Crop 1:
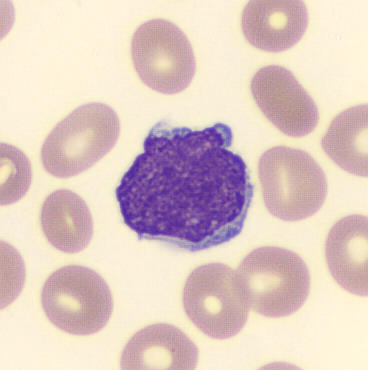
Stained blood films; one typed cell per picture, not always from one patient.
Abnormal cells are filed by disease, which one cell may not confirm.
Mantle cell lymphoma cell.
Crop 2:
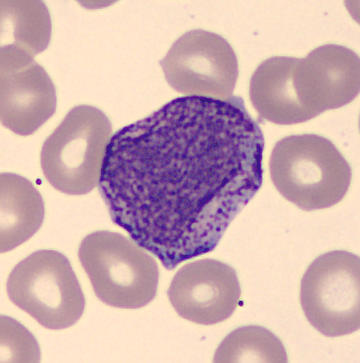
Promyelocyte.
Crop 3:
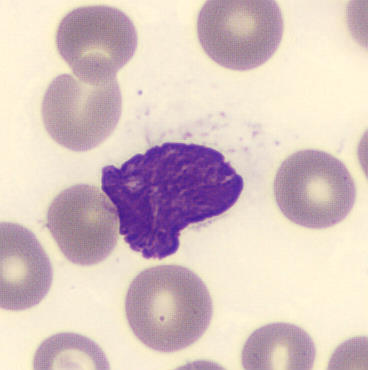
Lysed cell.
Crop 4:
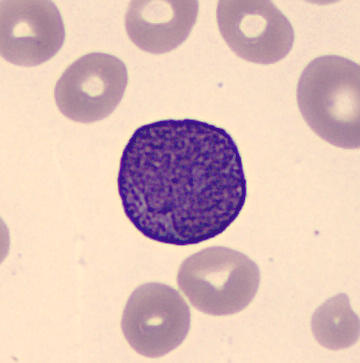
Acute promyelocytic leukemia (AML-M3) cell.
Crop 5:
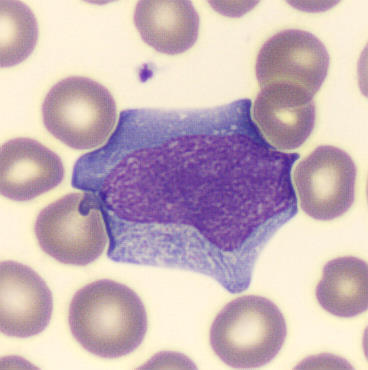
Hyperbasophilic/activated lymphocyte.
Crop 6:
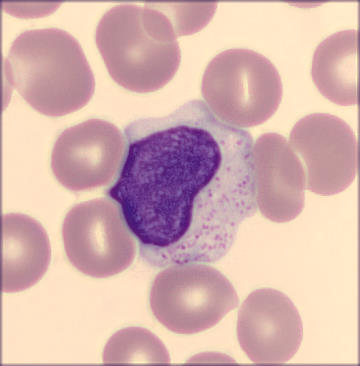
Large granular lymphocyte.
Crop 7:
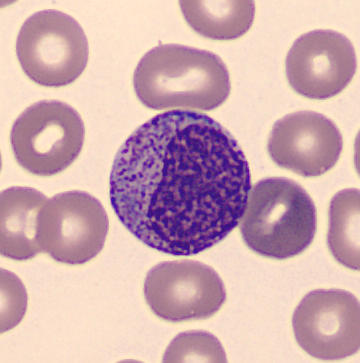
Metamyelocyte.
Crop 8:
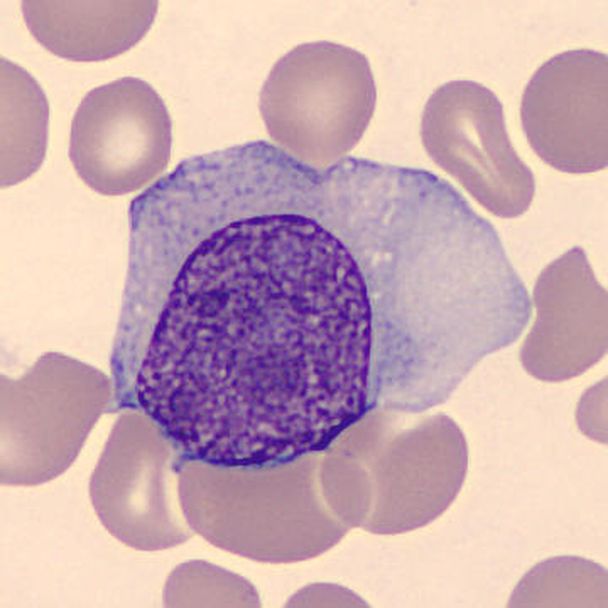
Large granular lymphocyte.